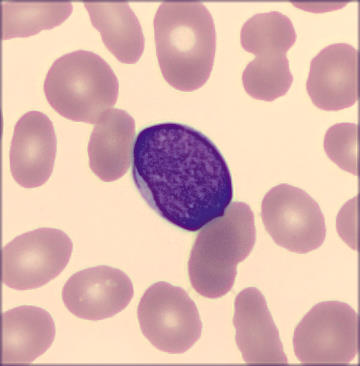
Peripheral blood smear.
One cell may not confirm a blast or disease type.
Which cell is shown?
Lymphoblast.